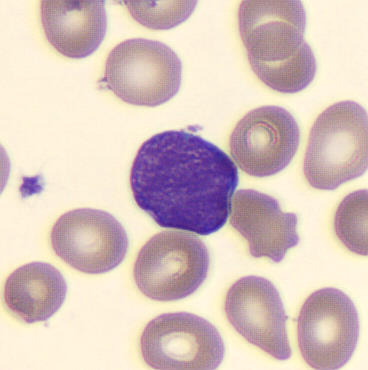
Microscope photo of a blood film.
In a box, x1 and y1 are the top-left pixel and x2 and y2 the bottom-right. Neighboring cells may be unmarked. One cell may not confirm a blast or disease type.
Lymphoblast: x1=127 y1=123 x2=241 y2=237